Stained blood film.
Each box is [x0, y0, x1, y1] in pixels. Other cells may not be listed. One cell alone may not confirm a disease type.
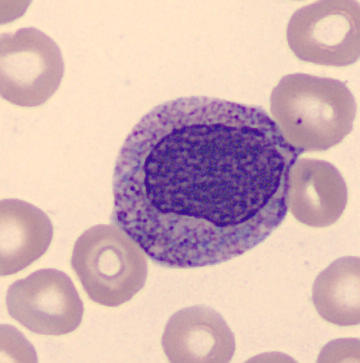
[111, 93, 291, 272]: myelocyte